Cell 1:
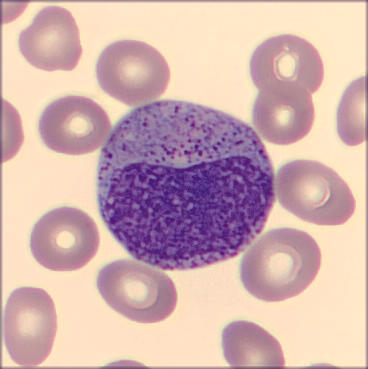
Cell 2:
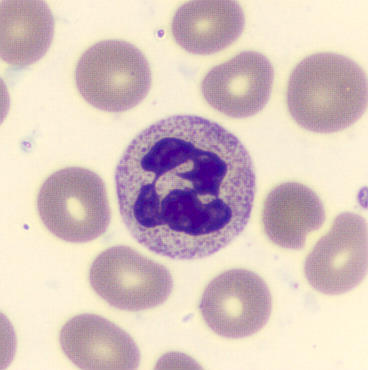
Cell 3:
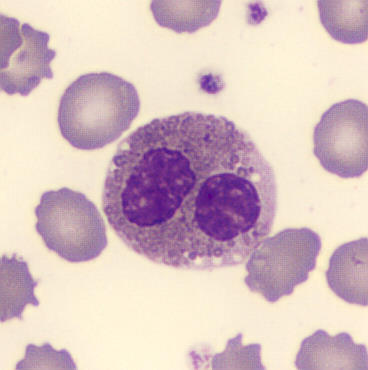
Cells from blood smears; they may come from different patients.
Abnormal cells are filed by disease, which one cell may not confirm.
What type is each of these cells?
Cell 1: promyelocyte
Cell 2: neutrophil
Cell 3: eosinophil